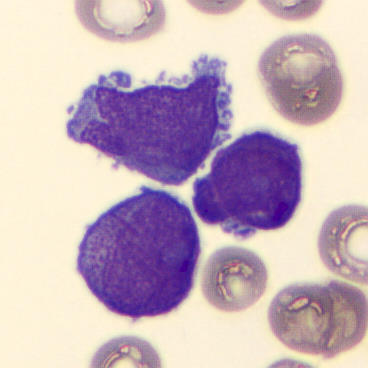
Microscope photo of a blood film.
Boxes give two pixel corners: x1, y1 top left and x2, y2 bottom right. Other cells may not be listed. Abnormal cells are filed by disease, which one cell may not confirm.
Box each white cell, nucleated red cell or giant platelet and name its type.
3 cells are marked: acute promyelocytic leukemia (AML-M3) cell (3).
Acute promyelocytic leukemia (AML-M3) cell: x1=63 y1=59 x2=233 y2=185
Acute promyelocytic leukemia (AML-M3) cell: x1=73 y1=184 x2=204 y2=321
Acute promyelocytic leukemia (AML-M3) cell: x1=194 y1=125 x2=308 y2=239